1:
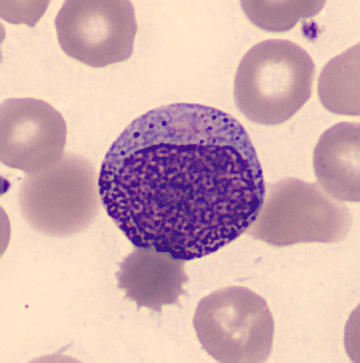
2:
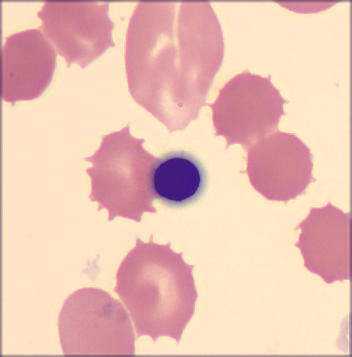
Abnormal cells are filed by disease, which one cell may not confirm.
Cells from blood smears; they may come from different patients.
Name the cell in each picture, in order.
1: promyelocyte
2: erythroblast